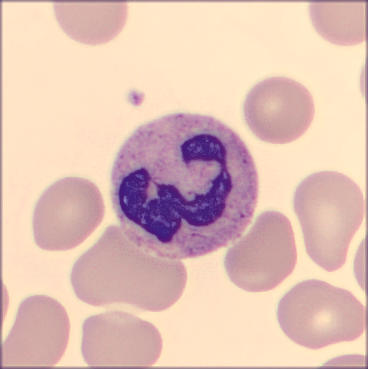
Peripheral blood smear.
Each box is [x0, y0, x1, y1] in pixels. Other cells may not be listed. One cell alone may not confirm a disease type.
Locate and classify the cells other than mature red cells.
Neutrophil: [108, 111, 259, 262]